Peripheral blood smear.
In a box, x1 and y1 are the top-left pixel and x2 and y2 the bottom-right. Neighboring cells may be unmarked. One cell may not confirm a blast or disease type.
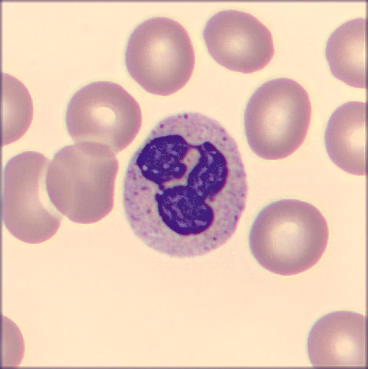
Neutrophil: x1=121 y1=109 x2=249 y2=258